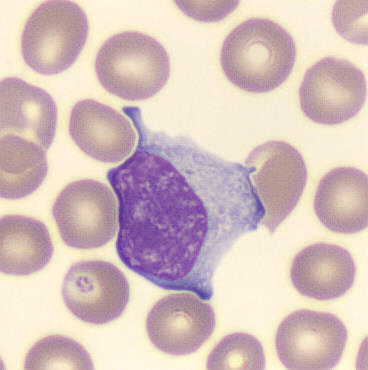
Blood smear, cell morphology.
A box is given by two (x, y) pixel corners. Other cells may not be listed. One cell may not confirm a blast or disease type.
(103, 129)-(265, 302): hyperbasophilic/activated lymphocyte